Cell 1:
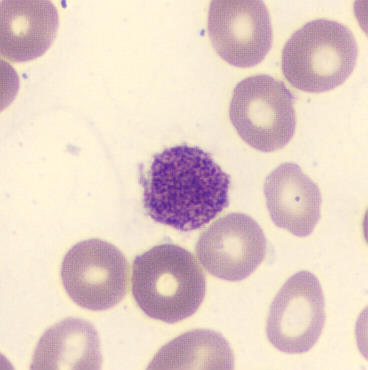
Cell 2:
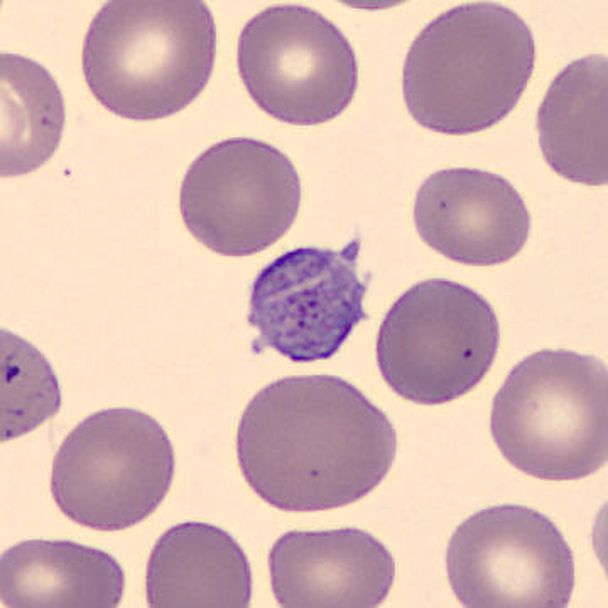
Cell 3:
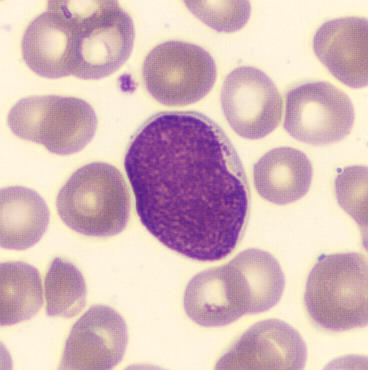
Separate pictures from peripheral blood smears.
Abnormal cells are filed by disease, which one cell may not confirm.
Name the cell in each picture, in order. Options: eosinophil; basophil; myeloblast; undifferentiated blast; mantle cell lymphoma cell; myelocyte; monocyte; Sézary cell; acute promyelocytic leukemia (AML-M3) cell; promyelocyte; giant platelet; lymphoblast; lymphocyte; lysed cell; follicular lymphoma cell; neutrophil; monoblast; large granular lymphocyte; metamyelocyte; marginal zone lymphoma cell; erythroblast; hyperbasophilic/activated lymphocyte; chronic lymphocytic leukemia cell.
Cell 1: giant platelet
Cell 2: giant platelet
Cell 3: lymphoblast